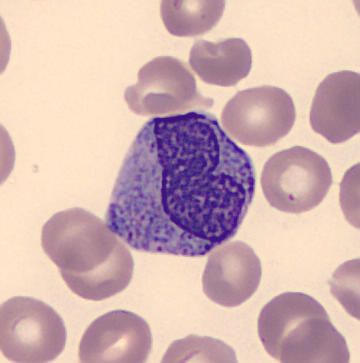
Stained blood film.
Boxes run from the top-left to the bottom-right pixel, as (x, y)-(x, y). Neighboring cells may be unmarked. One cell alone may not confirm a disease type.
Metamyelocyte: (104, 97)-(255, 260)